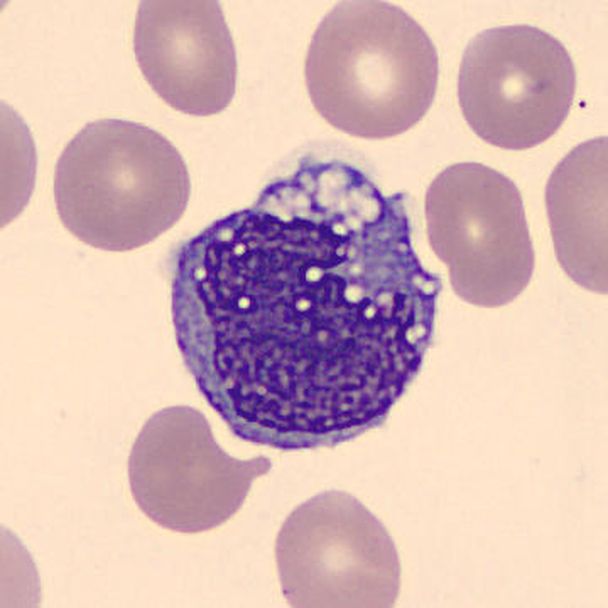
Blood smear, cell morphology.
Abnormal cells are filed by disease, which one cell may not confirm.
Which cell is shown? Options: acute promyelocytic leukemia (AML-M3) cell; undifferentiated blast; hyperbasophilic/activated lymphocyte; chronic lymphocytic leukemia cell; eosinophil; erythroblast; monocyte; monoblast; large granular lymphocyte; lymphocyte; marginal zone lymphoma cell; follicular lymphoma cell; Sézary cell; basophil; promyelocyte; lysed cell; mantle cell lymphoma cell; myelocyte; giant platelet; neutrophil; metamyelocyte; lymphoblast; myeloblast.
This is a monocyte.